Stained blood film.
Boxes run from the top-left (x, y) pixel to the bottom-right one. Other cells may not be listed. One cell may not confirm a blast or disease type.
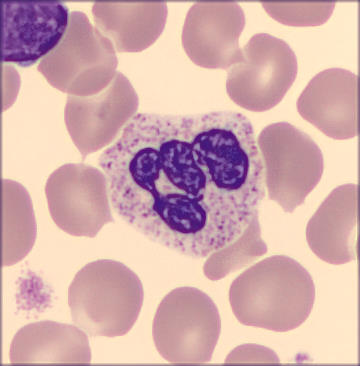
Neutrophil: (98, 105) to (267, 270)